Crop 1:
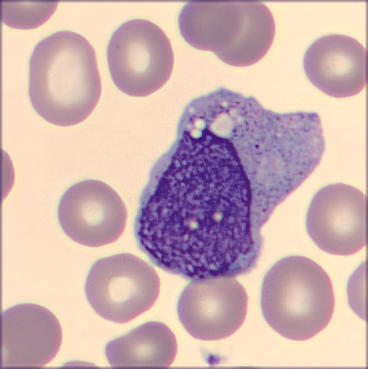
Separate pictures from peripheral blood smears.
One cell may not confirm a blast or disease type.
Monocyte.
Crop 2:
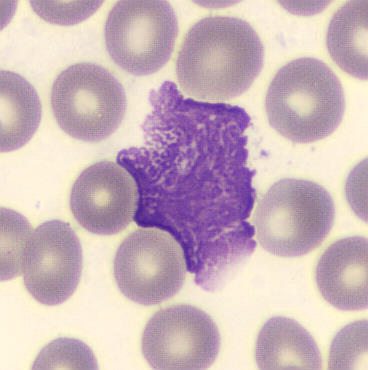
Lysed cell.
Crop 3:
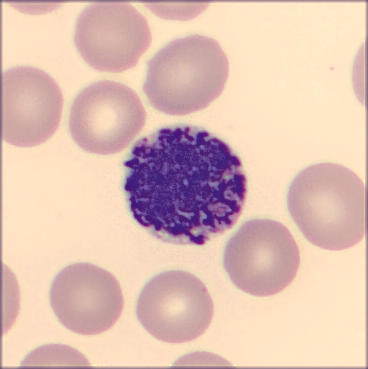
Basophil.